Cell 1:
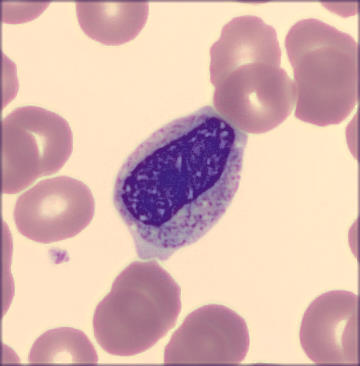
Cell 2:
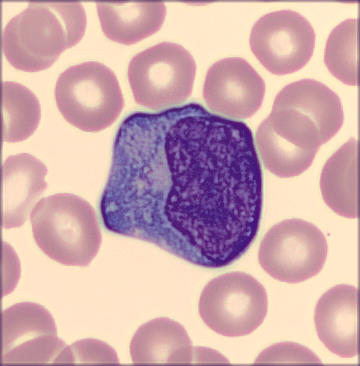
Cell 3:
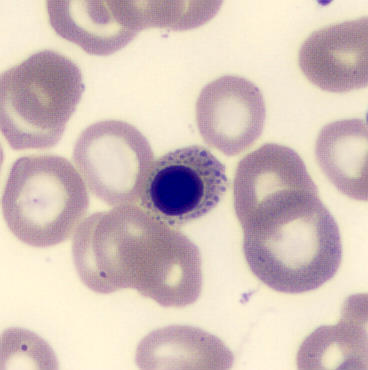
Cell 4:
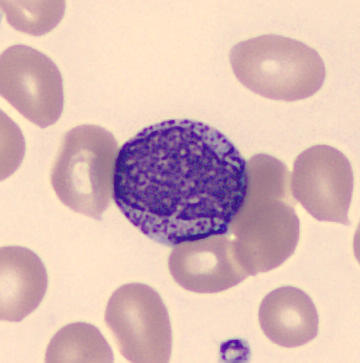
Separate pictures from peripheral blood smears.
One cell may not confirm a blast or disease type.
Cell 1: neutrophil
Cell 2: hyperbasophilic/activated lymphocyte
Cell 3: erythroblast
Cell 4: myelocyte